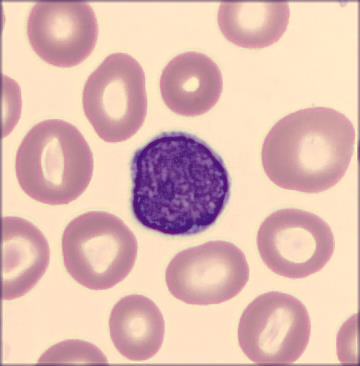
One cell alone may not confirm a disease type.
Blood smear, cell morphology.
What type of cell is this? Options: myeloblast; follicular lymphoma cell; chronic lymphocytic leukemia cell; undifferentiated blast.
The cell is a chronic lymphocytic leukemia cell.